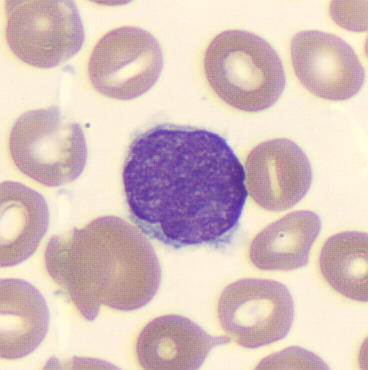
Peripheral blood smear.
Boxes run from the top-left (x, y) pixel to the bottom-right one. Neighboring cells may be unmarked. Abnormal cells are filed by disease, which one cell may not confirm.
Mantle cell lymphoma cell: (119, 119) to (250, 251)